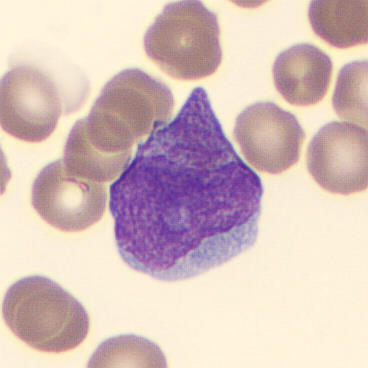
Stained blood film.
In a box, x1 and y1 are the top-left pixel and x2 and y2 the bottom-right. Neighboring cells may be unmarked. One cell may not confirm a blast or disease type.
x1=107 y1=85 x2=266 y2=290: acute promyelocytic leukemia (AML-M3) cell